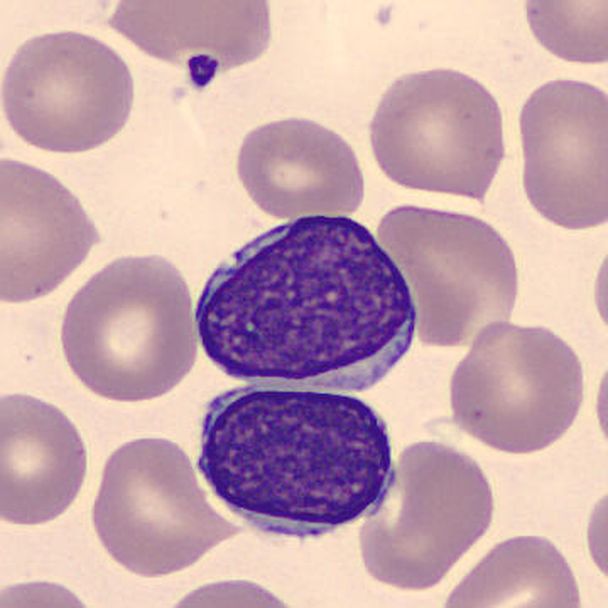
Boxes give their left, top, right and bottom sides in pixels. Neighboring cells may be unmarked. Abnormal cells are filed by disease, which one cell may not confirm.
Stained blood film.
Marginal zone lymphoma cell: left=193, top=213, right=419, bottom=396
Marginal zone lymphoma cell: left=199, top=381, right=394, bottom=538